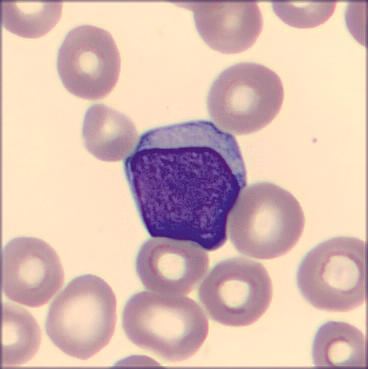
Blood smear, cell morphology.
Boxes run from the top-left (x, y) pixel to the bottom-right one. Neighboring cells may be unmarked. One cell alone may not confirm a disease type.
Lymphocyte: (122, 118) to (248, 249)